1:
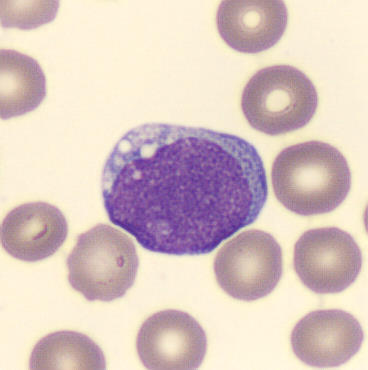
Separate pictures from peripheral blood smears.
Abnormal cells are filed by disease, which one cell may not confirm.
Undifferentiated blast.
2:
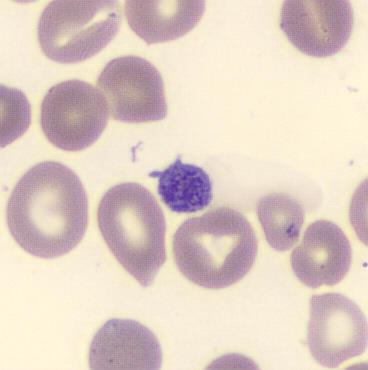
Giant platelet.
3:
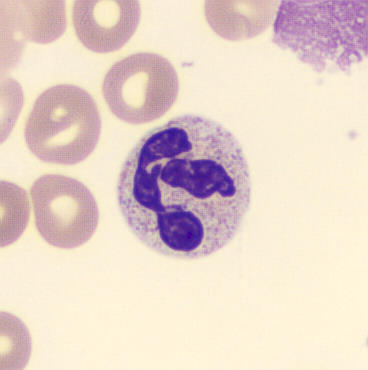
Neutrophil.
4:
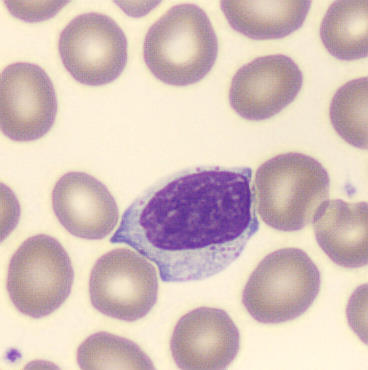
Large granular lymphocyte.
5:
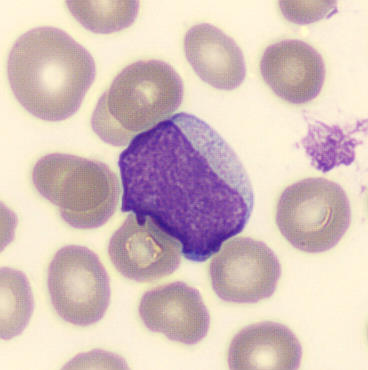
Myeloblast.
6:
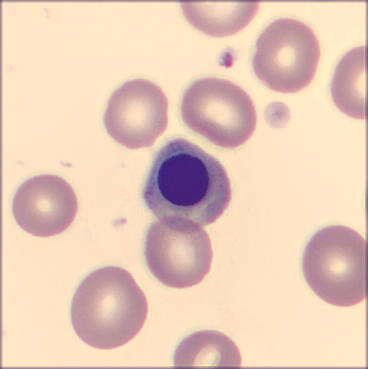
Erythroblast.